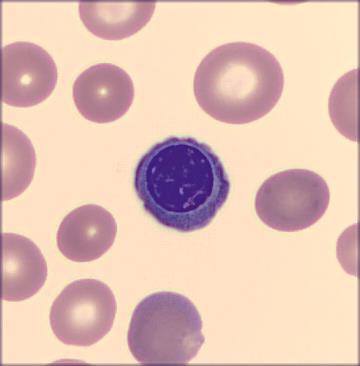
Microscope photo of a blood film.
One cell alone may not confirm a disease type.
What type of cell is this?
This is an erythroblast.